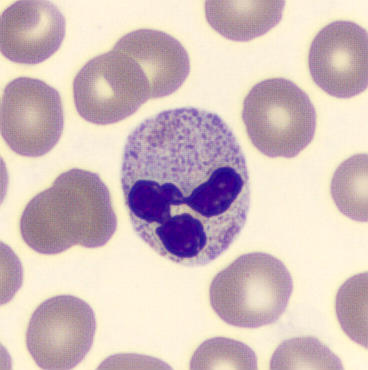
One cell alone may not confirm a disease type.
Peripheral blood smear.
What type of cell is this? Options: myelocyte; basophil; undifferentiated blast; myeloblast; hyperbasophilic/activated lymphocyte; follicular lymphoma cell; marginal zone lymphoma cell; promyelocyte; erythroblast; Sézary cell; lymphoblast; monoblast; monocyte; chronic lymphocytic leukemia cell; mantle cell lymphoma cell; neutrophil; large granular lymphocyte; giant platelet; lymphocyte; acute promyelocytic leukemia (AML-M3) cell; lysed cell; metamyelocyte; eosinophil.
Neutrophil.